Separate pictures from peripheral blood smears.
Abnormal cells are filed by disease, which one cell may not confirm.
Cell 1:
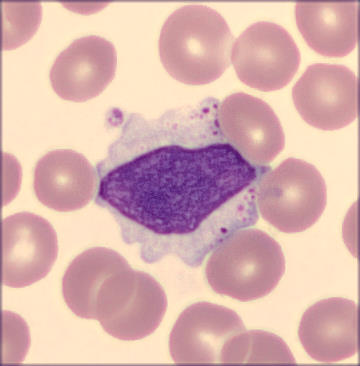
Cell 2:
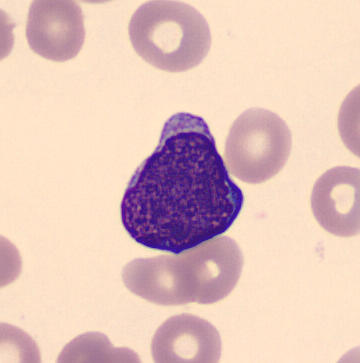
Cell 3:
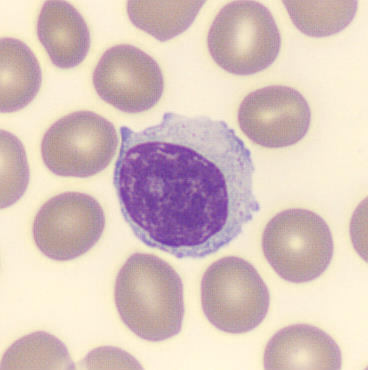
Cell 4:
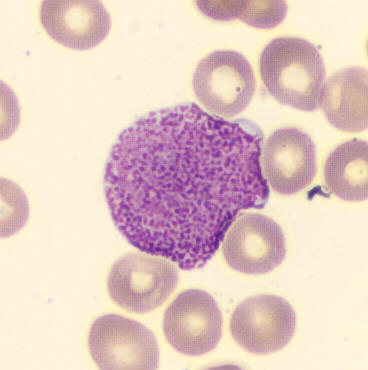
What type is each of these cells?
Cell 1: large granular lymphocyte
Cell 2: lymphoblast
Cell 3: large granular lymphocyte
Cell 4: acute promyelocytic leukemia (AML-M3) cell